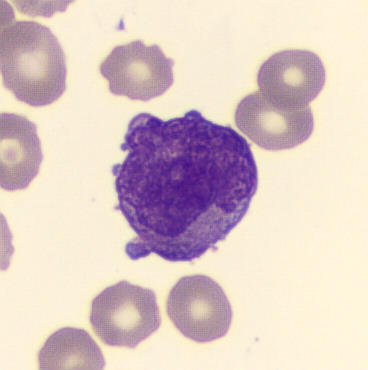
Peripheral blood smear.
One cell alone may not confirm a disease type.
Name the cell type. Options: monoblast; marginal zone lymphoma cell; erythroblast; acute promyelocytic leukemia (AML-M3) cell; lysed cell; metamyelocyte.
Acute promyelocytic leukemia (AML-M3) cell.